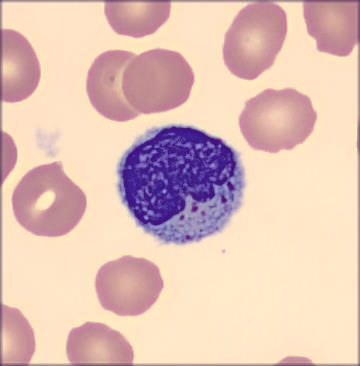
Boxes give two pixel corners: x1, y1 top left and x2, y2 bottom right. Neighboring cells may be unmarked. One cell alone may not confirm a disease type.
Peripheral blood smear.
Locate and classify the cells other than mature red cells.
Large granular lymphocyte: x1=114 y1=127 x2=248 y2=253